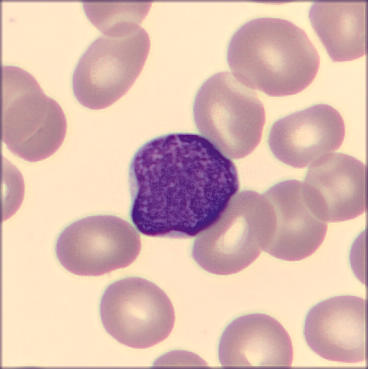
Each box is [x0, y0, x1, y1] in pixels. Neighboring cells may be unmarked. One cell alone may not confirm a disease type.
Peripheral blood smear.
[126, 130, 239, 241]: lymphoblast